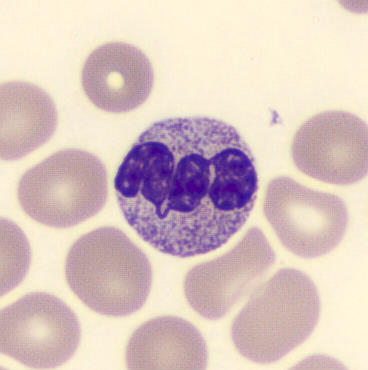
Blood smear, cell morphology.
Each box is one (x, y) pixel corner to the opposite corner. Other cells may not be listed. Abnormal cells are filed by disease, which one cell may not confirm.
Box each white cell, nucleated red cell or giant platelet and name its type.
Neutrophil: (110, 113) to (263, 262)